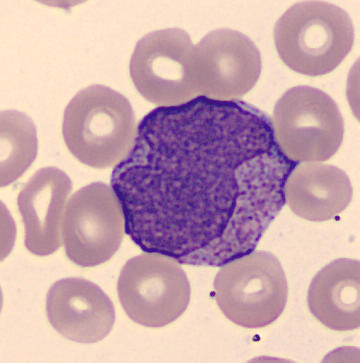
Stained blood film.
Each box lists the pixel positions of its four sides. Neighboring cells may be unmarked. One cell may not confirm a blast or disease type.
left=107, top=94, right=295, bottom=269: promyelocyte